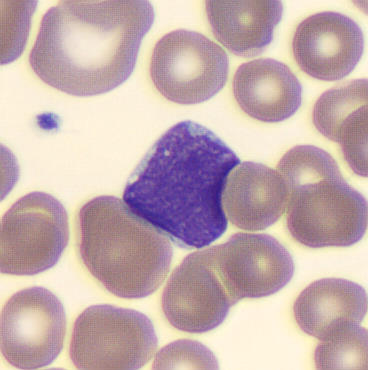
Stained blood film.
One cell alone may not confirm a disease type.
Cell type: undifferentiated blast.